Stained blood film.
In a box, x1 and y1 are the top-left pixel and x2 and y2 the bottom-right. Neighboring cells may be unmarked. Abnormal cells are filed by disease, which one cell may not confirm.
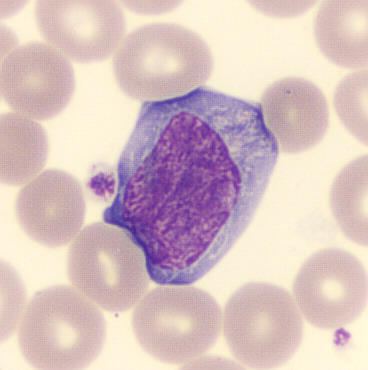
Hyperbasophilic/activated lymphocyte: x1=104 y1=84 x2=278 y2=288